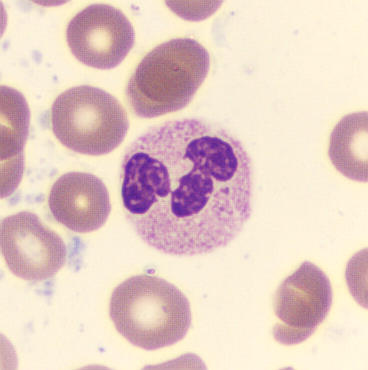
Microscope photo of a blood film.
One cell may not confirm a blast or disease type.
Neutrophil.